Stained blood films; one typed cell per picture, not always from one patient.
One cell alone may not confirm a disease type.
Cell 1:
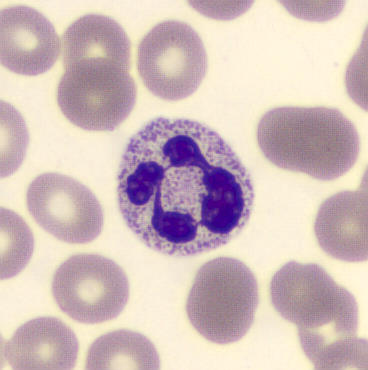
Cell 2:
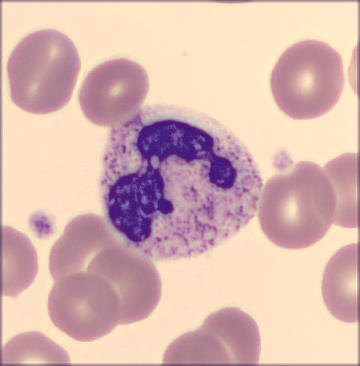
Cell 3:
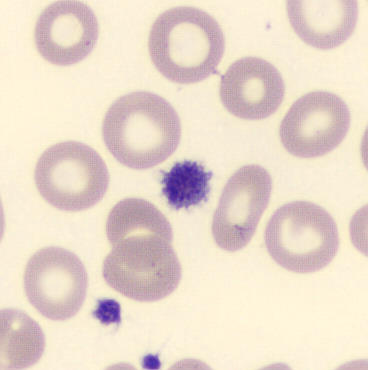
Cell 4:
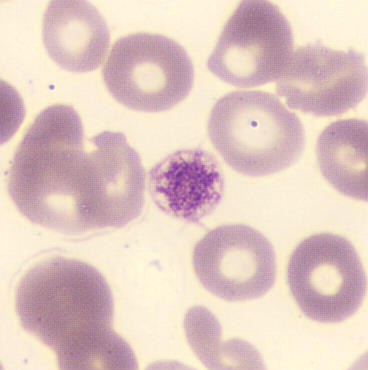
Cell 1: neutrophil
Cell 2: neutrophil
Cell 3: giant platelet
Cell 4: giant platelet